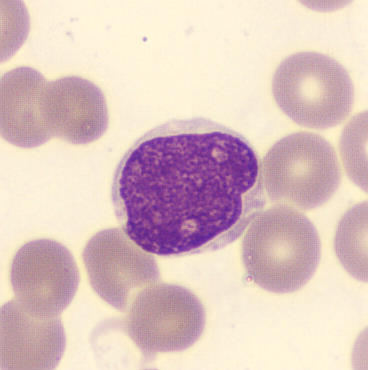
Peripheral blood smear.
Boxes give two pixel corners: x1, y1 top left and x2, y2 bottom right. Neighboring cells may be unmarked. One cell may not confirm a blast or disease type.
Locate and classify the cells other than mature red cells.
Myeloblast: x1=111 y1=114 x2=263 y2=259